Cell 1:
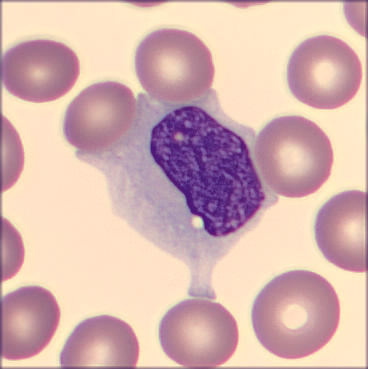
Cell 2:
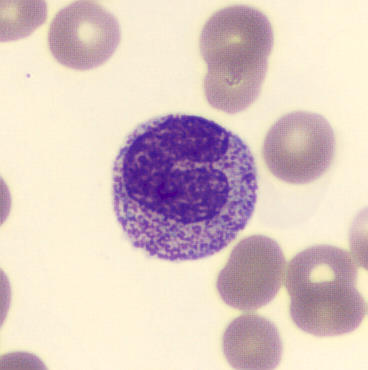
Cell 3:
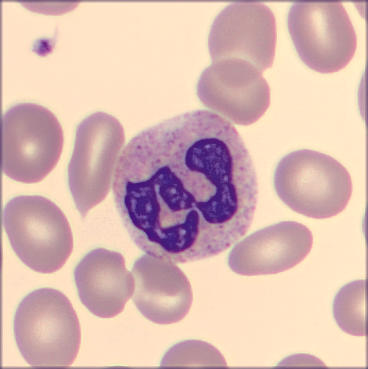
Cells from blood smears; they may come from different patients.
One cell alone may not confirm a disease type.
Cell 1: hyperbasophilic/activated lymphocyte
Cell 2: metamyelocyte
Cell 3: neutrophil